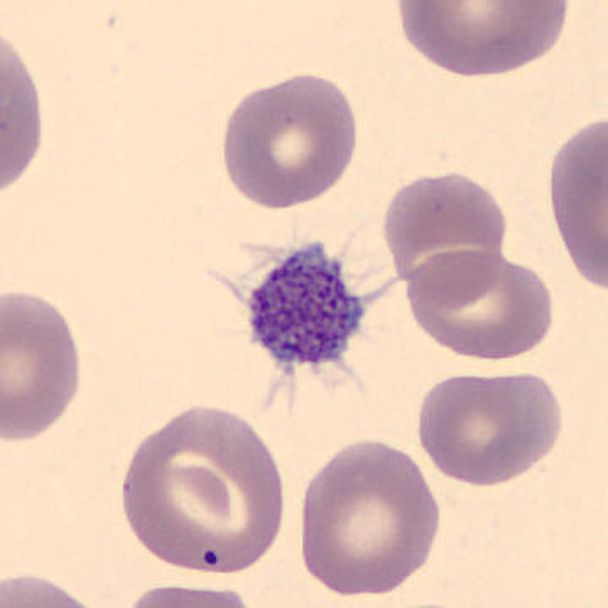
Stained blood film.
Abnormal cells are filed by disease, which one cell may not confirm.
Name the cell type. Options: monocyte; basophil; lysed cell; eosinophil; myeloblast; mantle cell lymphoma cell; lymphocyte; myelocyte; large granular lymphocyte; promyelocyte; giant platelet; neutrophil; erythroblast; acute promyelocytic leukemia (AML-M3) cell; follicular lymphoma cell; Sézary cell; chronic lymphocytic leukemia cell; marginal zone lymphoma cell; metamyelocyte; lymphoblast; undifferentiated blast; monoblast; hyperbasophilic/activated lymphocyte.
The cell is a giant platelet.